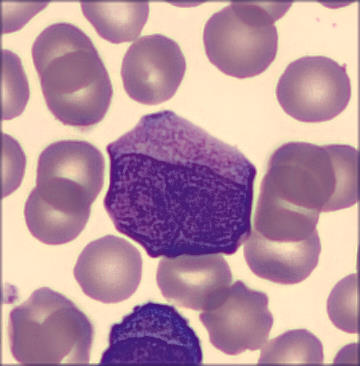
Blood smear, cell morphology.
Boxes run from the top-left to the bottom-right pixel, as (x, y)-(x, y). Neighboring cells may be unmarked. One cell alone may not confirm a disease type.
(101, 111)-(254, 258): acute promyelocytic leukemia (AML-M3) cell